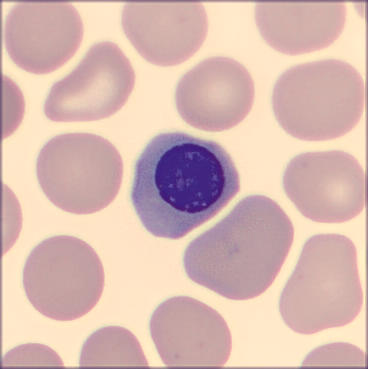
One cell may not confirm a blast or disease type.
Stained blood film.
Cell type: erythroblast.